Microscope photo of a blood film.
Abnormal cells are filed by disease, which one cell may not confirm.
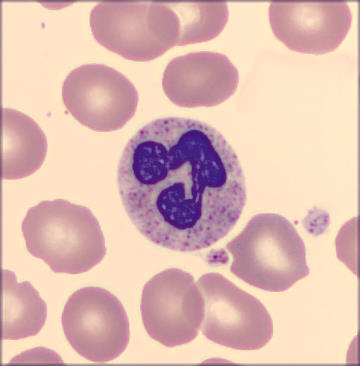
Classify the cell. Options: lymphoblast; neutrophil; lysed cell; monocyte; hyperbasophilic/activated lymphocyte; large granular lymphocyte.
Neutrophil.